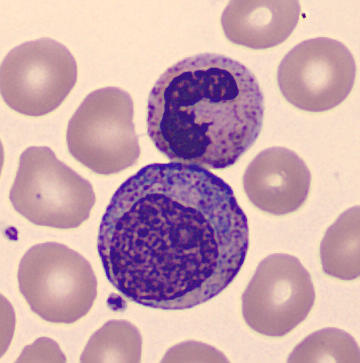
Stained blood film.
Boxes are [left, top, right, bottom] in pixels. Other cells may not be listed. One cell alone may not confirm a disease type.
Promyelocyte: [94, 158, 250, 311]